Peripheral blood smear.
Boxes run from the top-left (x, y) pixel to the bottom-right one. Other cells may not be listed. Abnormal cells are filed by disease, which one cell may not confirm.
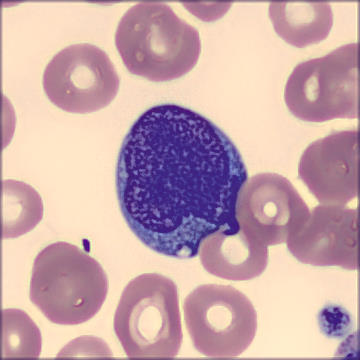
Myeloblast: (112, 103) to (248, 259)
Myeloblast: (328, 327) to (359, 359)